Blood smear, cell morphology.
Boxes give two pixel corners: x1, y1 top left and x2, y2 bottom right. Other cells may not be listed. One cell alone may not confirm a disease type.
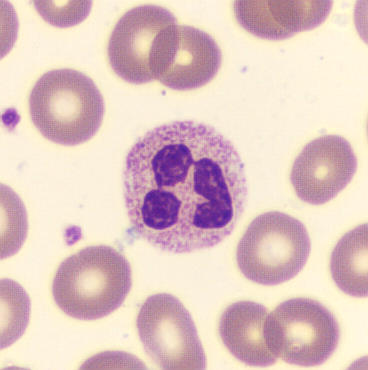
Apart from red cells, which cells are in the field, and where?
Neutrophil: x1=120 y1=118 x2=251 y2=256